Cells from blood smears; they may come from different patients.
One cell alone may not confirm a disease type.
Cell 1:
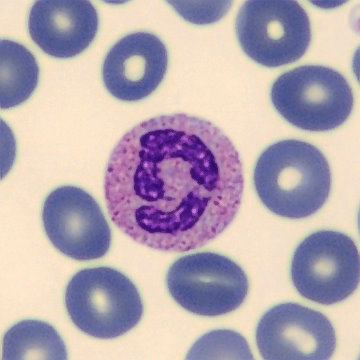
Neutrophil.
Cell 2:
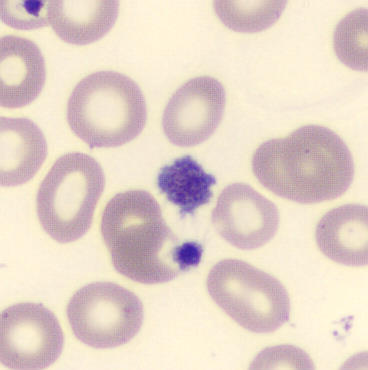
Giant platelet.
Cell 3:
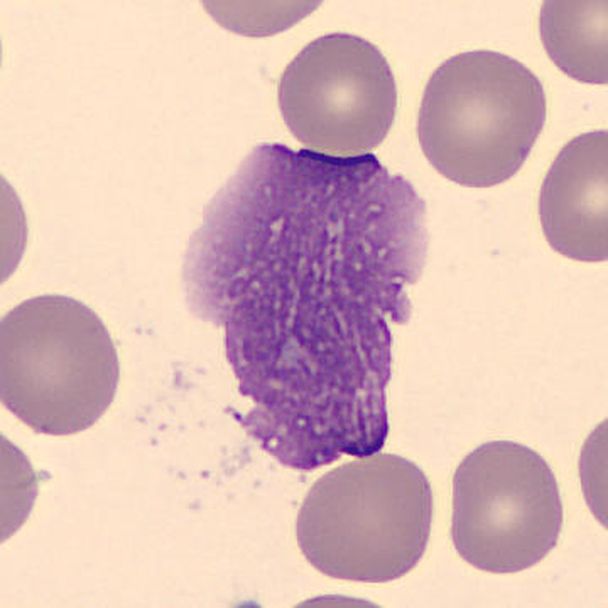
Lysed cell.
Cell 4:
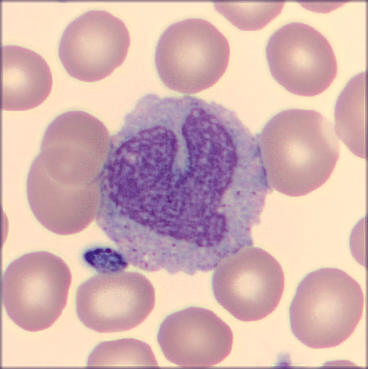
Monocyte.